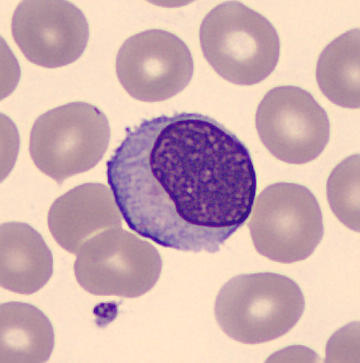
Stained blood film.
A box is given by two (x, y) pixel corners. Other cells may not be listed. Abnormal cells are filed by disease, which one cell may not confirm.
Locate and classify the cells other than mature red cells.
Hyperbasophilic/activated lymphocyte: (105, 110)-(257, 255)